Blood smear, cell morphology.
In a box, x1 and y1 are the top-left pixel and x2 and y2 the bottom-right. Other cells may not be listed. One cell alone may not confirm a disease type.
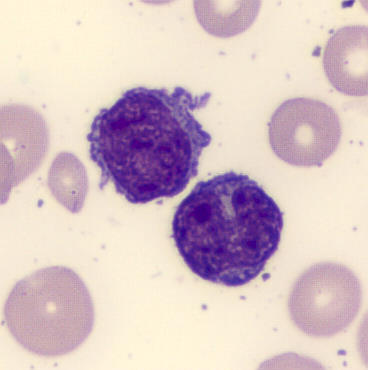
x1=87 y1=81 x2=211 y2=205: lymphoblast
x1=170 y1=169 x2=286 y2=288: lymphoblast